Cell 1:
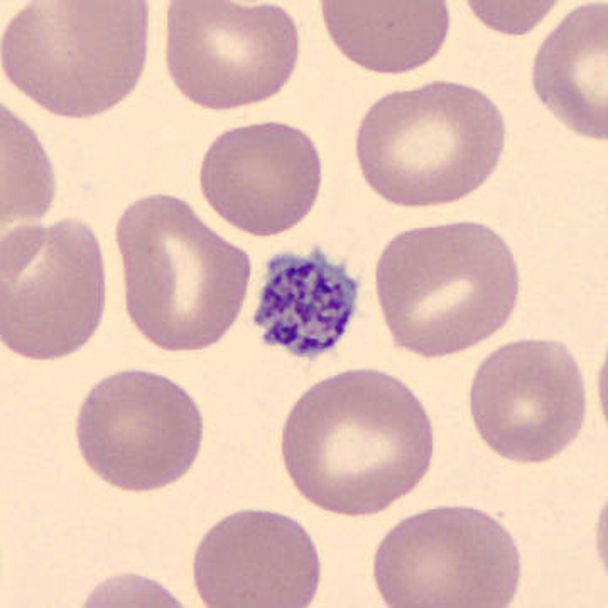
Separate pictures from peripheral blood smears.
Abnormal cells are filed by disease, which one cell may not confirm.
Giant platelet.
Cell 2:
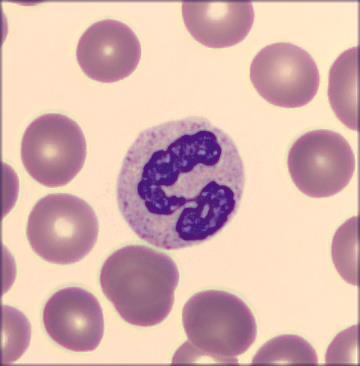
Neutrophil.
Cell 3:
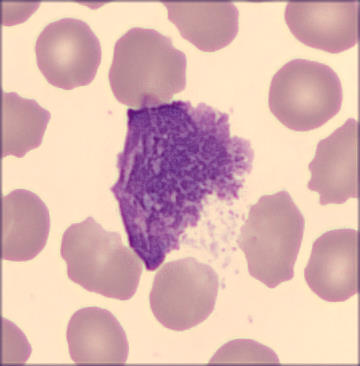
Lysed cell.